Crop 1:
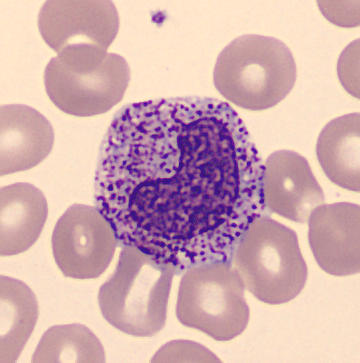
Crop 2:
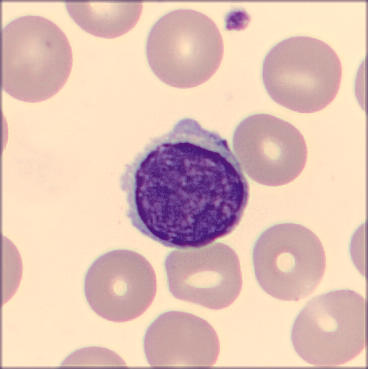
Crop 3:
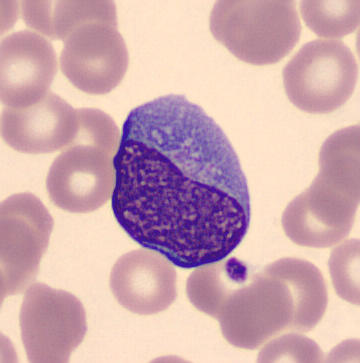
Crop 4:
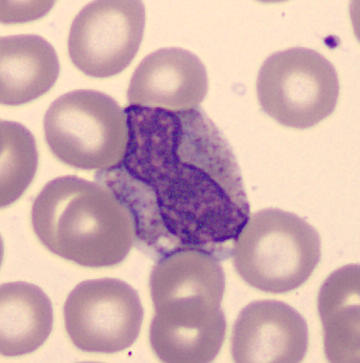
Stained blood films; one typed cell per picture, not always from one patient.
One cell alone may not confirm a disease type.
Crop 1: metamyelocyte
Crop 2: chronic lymphocytic leukemia cell
Crop 3: hyperbasophilic/activated lymphocyte
Crop 4: metamyelocyte